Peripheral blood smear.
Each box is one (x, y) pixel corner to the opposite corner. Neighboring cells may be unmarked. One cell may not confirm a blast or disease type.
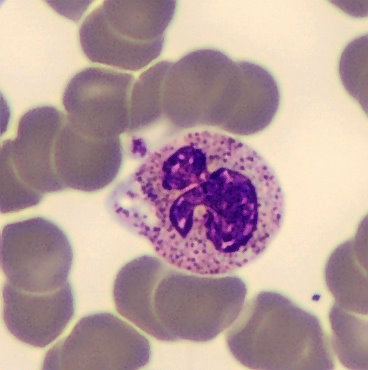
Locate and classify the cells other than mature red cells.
Neutrophil: (113, 126) to (288, 278)